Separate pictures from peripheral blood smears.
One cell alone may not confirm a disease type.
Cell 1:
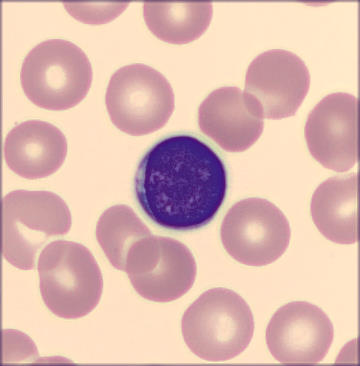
Lymphocyte.
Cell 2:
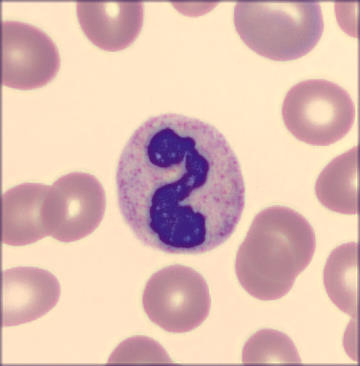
Neutrophil.
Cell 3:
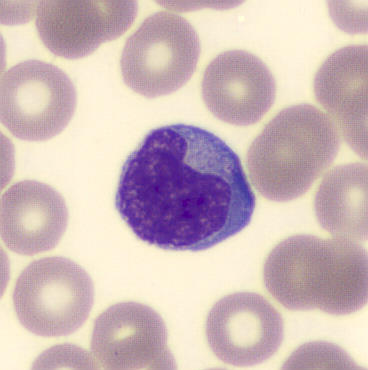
Hyperbasophilic/activated lymphocyte.
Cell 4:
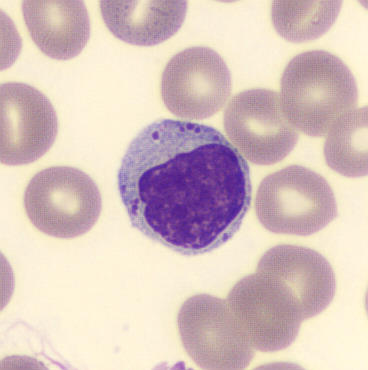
Large granular lymphocyte.
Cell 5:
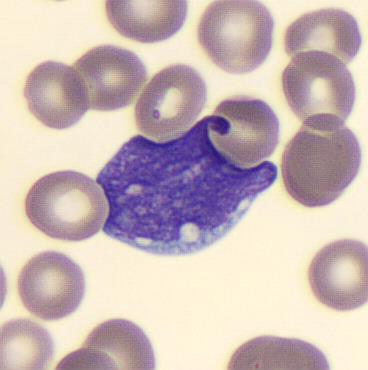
Myeloblast.
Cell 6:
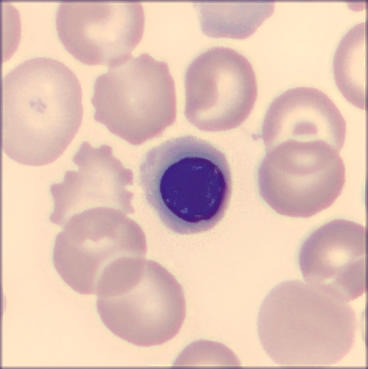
Erythroblast.